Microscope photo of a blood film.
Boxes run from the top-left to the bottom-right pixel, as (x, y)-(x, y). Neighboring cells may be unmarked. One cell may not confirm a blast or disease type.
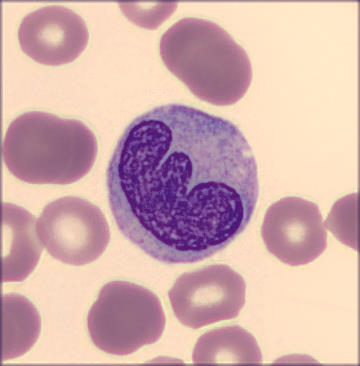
(104, 102)-(259, 266): monocyte